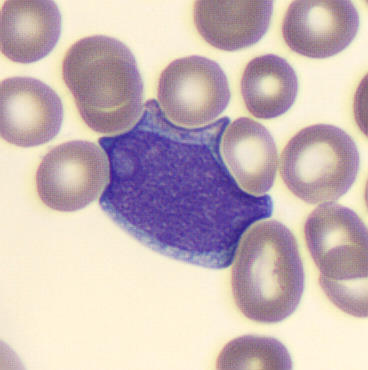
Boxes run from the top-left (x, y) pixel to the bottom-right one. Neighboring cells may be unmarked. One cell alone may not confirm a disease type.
Microscope photo of a blood film.
(90, 99) to (274, 272): myeloblast